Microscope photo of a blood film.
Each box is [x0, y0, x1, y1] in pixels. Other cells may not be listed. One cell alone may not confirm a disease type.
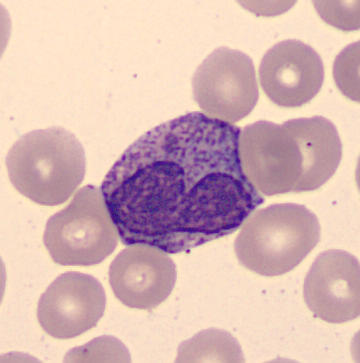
[99, 110, 258, 256]: metamyelocyte